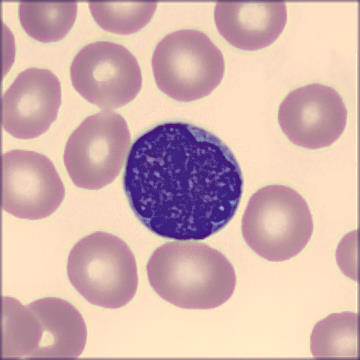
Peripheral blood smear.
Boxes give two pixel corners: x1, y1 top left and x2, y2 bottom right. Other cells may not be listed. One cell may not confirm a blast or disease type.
Undifferentiated blast: x1=122 y1=118 x2=245 y2=243